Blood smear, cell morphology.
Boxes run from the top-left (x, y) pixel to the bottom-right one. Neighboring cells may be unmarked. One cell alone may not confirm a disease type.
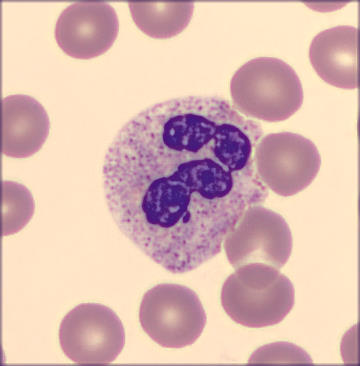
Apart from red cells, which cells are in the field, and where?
Neutrophil: (99, 93) to (266, 276)